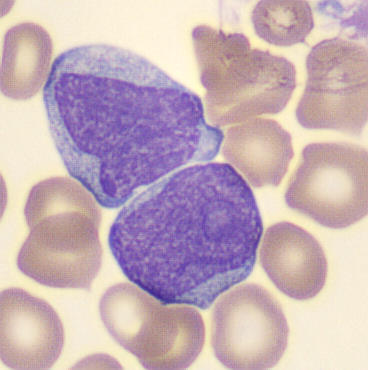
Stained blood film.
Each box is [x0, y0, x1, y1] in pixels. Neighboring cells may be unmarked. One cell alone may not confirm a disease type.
[41, 40, 221, 213]: myeloblast
[108, 160, 266, 308]: myeloblast